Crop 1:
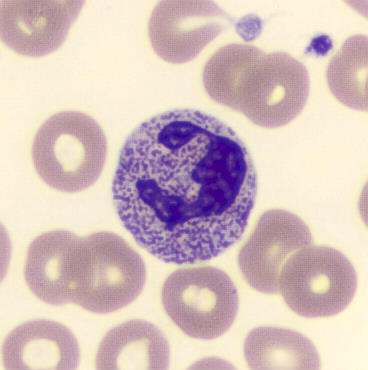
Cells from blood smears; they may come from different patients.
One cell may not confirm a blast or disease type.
Neutrophil.
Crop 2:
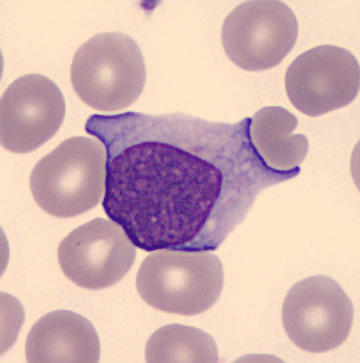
Hyperbasophilic/activated lymphocyte.
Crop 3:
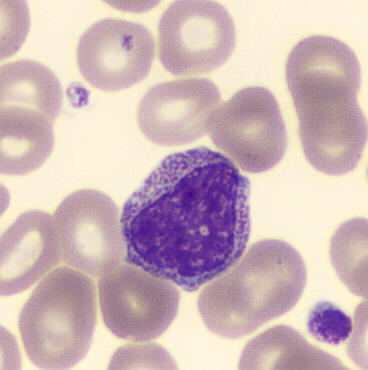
Myelocyte.
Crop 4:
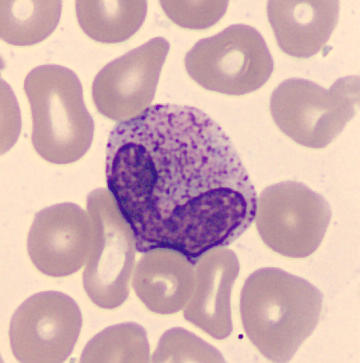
Metamyelocyte.
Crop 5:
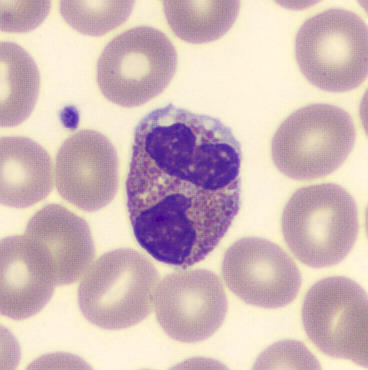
Eosinophil.
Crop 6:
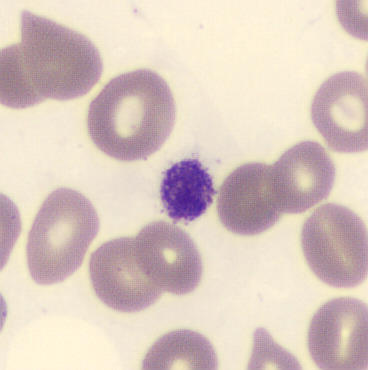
Giant platelet.